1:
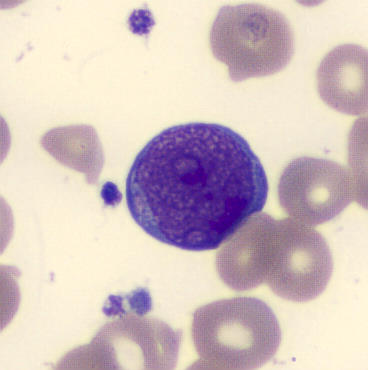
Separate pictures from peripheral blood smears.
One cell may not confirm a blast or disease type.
Myeloblast.
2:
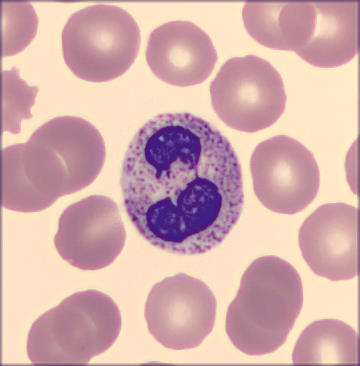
Neutrophil.